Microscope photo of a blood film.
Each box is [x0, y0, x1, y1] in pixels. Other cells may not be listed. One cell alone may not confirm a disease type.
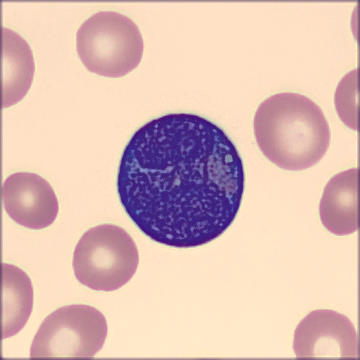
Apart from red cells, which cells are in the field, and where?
Acute promyelocytic leukemia (AML-M3) cell: [115, 111, 248, 250]